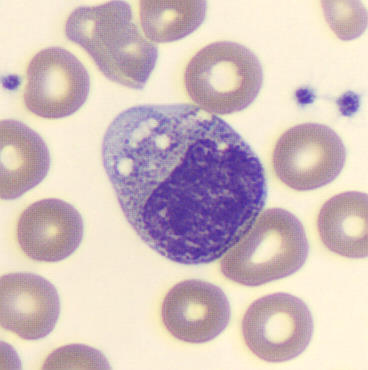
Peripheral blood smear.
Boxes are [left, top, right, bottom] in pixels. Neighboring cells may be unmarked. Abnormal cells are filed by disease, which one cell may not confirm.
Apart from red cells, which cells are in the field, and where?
Myelocyte: [99, 99, 271, 268]